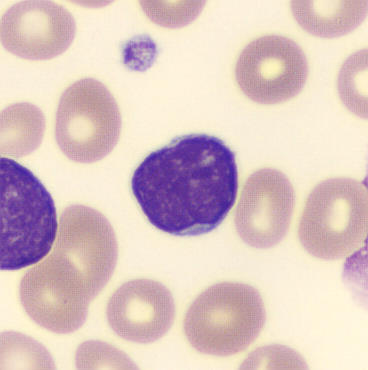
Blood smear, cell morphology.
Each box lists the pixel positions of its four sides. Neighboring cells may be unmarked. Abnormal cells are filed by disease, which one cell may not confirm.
Mantle cell lymphoma cell: left=129, top=128, right=241, bottom=239